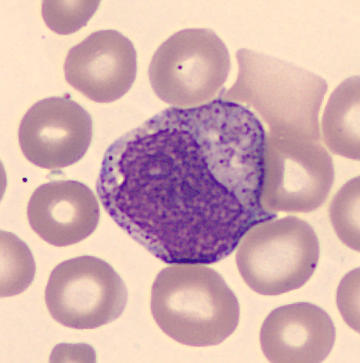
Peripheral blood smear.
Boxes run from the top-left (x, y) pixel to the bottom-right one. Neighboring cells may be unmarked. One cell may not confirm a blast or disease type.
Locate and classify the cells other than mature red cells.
Myelocyte: (95, 98) to (279, 266)